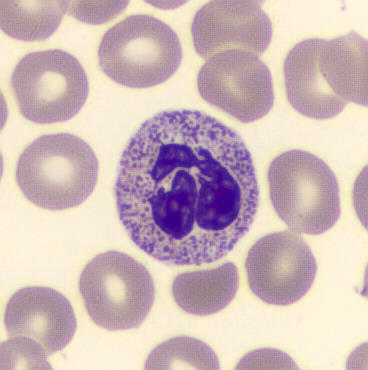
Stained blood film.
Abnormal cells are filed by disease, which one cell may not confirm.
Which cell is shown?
This is a neutrophil.